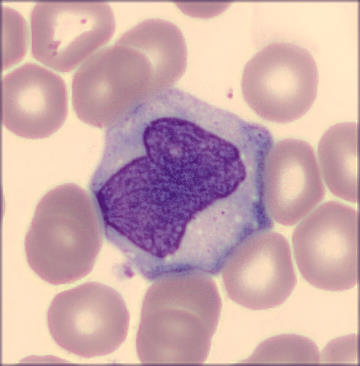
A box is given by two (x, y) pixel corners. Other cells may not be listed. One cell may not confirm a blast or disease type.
Peripheral blood smear.
(90, 88)-(270, 281): monocyte